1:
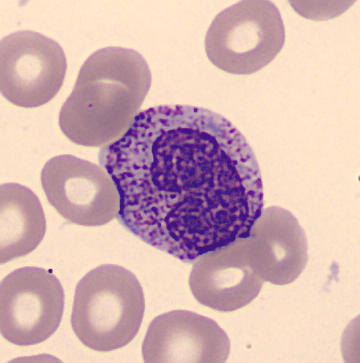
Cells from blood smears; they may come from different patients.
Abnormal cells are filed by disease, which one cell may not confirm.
Metamyelocyte.
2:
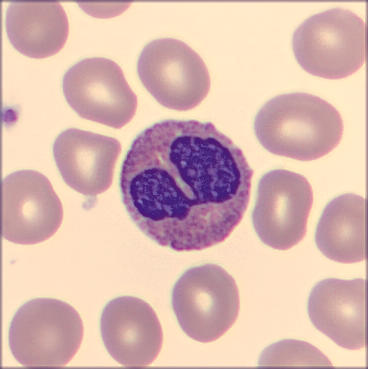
Eosinophil.
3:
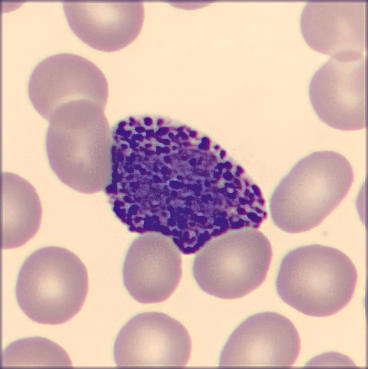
Basophil.
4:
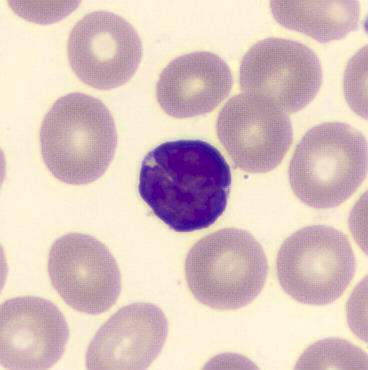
Follicular lymphoma cell.